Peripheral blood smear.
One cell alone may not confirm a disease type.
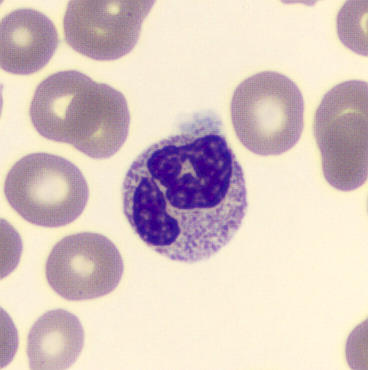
Neutrophil.